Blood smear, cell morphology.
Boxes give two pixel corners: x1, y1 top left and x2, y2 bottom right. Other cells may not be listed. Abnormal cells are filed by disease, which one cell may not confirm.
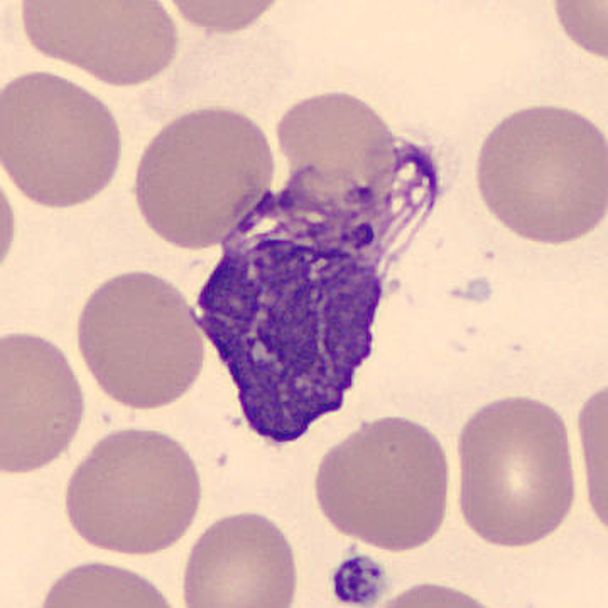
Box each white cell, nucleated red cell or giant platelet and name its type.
Lysed cell: x1=194 y1=159 x2=430 y2=447